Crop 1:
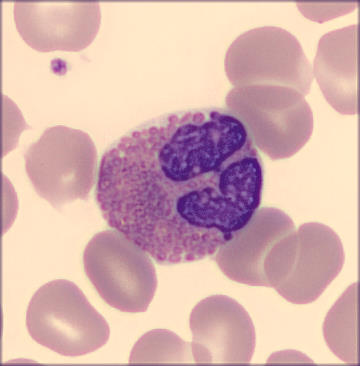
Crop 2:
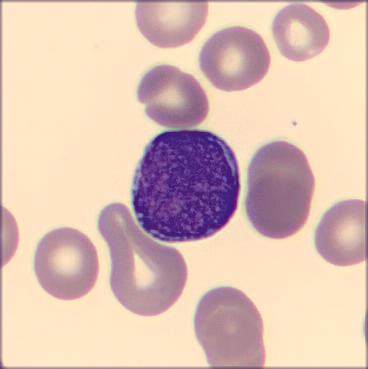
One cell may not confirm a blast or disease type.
Separate pictures from peripheral blood smears.
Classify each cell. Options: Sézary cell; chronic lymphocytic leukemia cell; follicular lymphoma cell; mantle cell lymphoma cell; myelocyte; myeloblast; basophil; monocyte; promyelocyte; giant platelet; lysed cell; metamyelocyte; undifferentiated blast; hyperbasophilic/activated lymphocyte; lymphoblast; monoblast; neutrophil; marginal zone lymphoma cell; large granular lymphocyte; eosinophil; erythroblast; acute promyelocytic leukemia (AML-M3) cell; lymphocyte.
Crop 1: eosinophil
Crop 2: undifferentiated blast